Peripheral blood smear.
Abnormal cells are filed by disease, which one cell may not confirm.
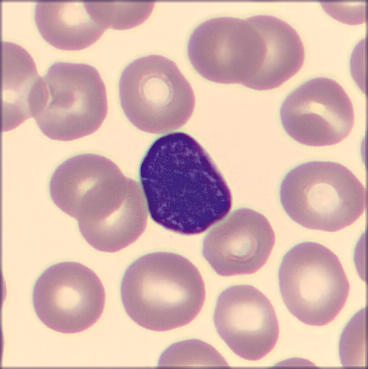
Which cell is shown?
The cell is a follicular lymphoma cell.